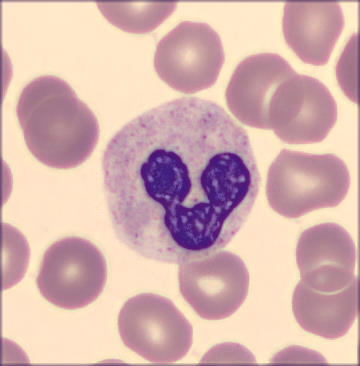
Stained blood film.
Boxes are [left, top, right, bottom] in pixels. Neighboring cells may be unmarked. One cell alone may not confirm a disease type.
Neutrophil: [99, 95, 258, 266]